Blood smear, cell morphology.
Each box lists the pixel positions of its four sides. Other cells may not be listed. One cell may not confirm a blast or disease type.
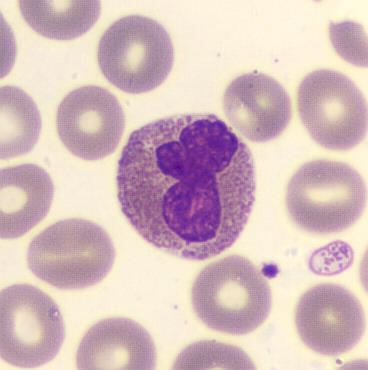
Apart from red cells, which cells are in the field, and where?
Eosinophil: left=114, top=110, right=259, bottom=263